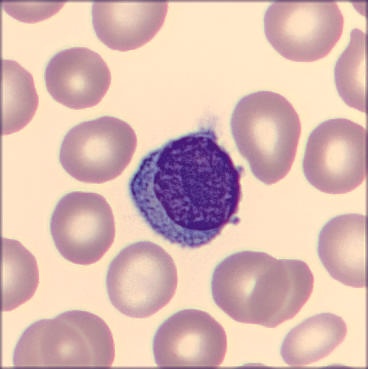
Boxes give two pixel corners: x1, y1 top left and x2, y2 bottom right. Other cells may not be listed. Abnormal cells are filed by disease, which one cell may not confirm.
Microscope photo of a blood film.
Lymphocyte: x1=128 y1=125 x2=242 y2=248